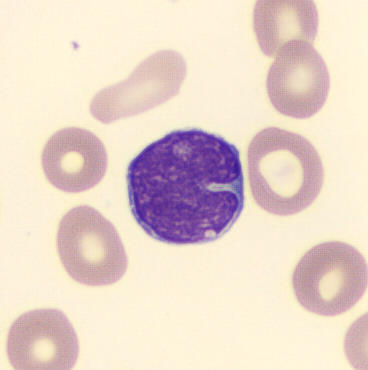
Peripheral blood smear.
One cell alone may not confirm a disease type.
Mantle cell lymphoma cell.